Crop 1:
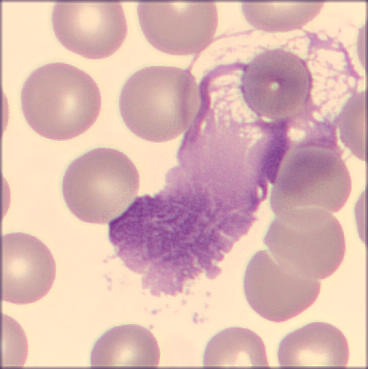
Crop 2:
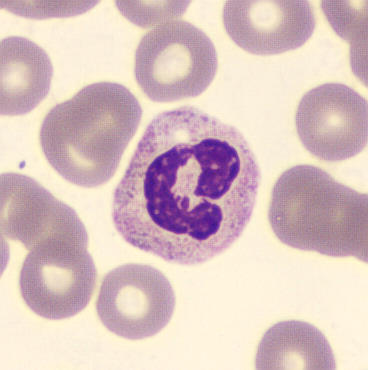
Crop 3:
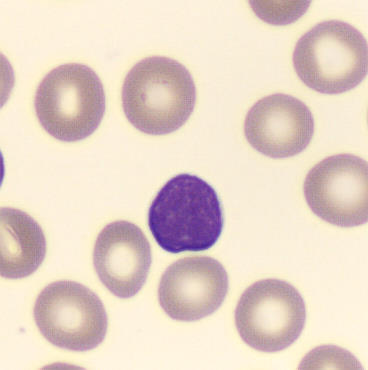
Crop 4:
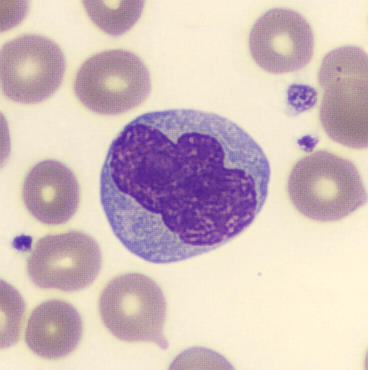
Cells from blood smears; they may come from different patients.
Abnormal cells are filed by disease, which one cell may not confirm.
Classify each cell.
Crop 1: lysed cell
Crop 2: neutrophil
Crop 3: follicular lymphoma cell
Crop 4: monocyte